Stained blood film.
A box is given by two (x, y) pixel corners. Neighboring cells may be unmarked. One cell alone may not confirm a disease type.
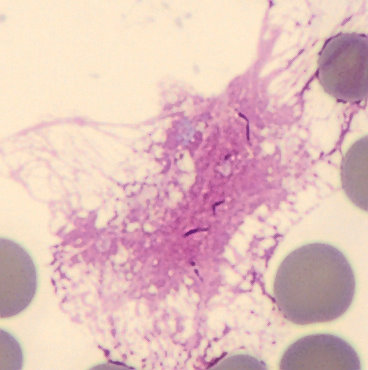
Lysed cell: (43, 29)-(319, 341)